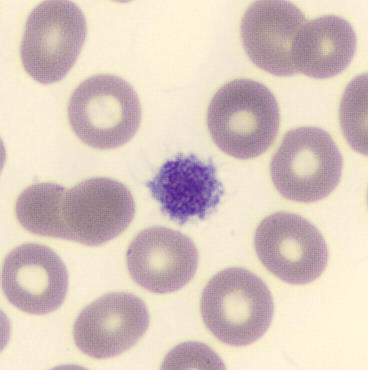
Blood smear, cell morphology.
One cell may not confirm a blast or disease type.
Classified as a giant platelet.